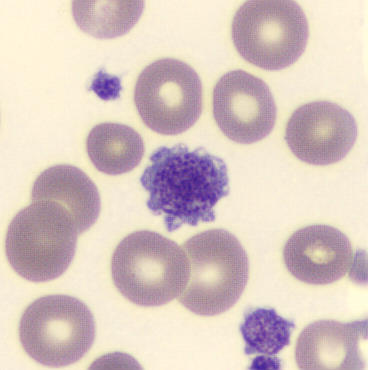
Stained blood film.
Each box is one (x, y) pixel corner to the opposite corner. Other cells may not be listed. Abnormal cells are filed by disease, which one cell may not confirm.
Giant platelet: (137, 140) to (232, 232)